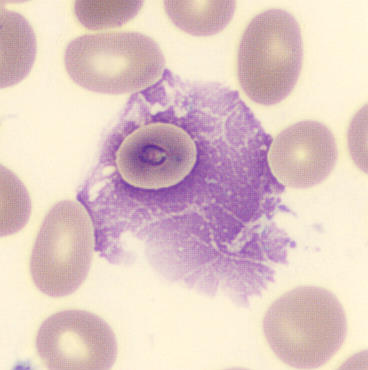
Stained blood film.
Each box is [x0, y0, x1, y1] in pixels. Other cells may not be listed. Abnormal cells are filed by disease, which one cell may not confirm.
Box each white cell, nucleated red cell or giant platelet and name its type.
Lysed cell: [70, 65, 293, 305]